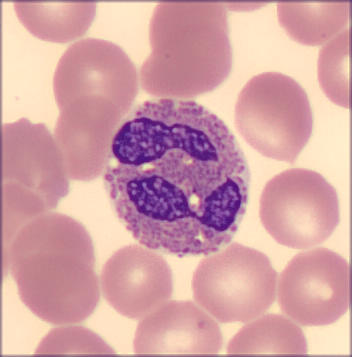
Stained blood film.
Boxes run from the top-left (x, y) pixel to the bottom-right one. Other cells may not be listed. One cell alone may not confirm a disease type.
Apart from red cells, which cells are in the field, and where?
Eosinophil: (103, 96) to (251, 258)